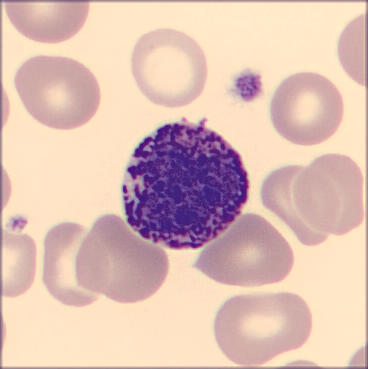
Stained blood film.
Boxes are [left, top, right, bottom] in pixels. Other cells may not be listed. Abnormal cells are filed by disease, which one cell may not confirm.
Basophil: [121, 117, 251, 250]